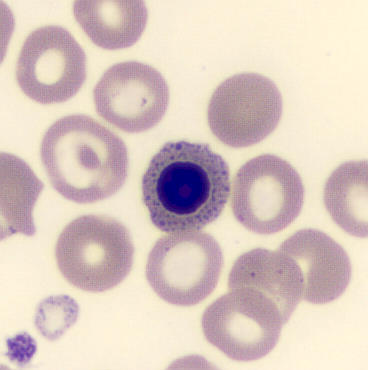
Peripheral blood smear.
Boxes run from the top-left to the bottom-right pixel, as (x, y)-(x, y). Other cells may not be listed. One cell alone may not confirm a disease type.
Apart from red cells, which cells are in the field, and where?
Erythroblast: (138, 138)-(232, 232)